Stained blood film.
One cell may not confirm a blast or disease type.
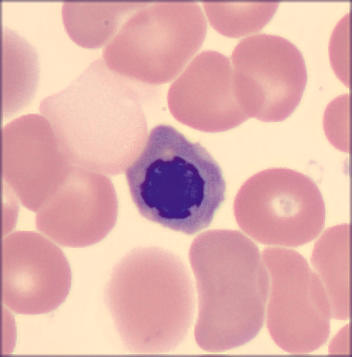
Cell type: erythroblast.